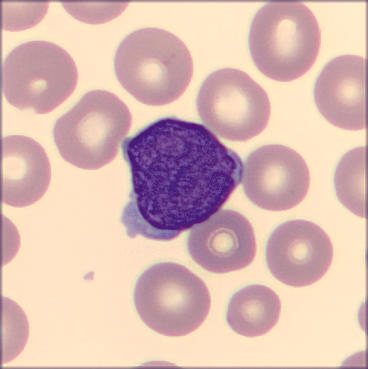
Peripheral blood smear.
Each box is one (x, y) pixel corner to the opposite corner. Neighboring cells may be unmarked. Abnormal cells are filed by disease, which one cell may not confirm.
(122, 115) to (241, 242): Sézary cell